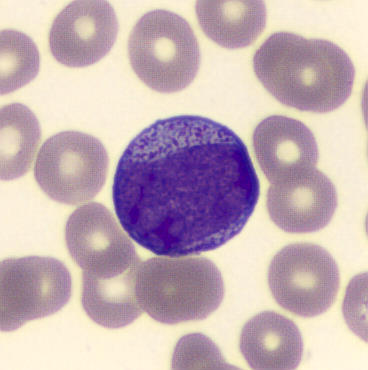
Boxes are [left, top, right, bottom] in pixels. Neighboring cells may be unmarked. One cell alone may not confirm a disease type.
Microscope photo of a blood film.
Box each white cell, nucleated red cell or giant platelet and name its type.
Promyelocyte: [110, 110, 261, 257]